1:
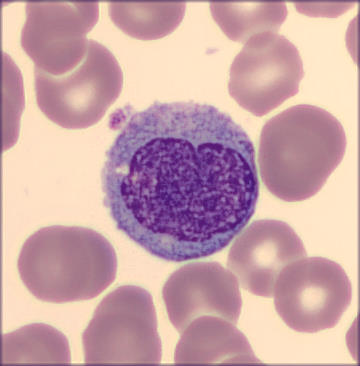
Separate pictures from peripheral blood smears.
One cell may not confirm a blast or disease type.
Monocyte.
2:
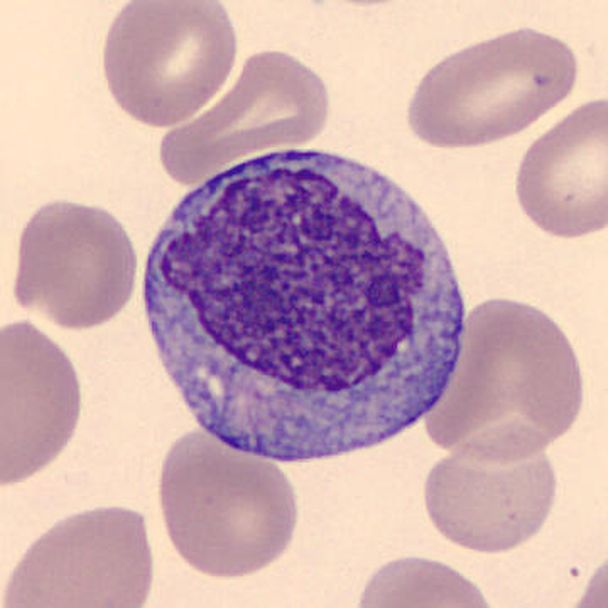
Monoblast.
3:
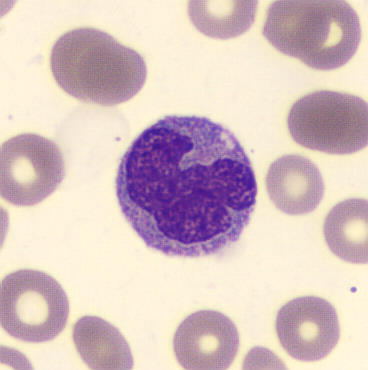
Monocyte.